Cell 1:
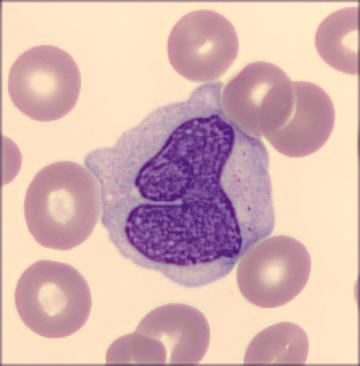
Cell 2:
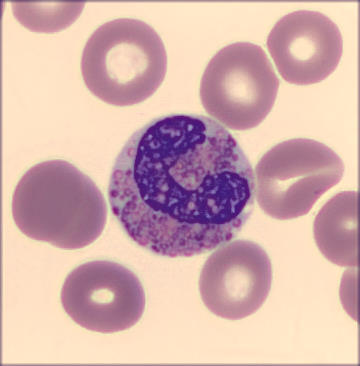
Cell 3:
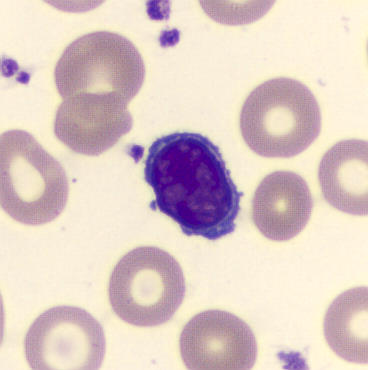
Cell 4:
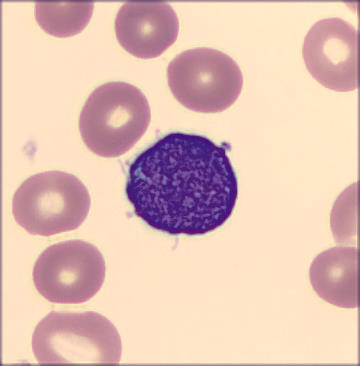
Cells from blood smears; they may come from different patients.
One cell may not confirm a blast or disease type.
Cell 1: monocyte
Cell 2: eosinophil
Cell 3: lymphocyte
Cell 4: lymphoblast